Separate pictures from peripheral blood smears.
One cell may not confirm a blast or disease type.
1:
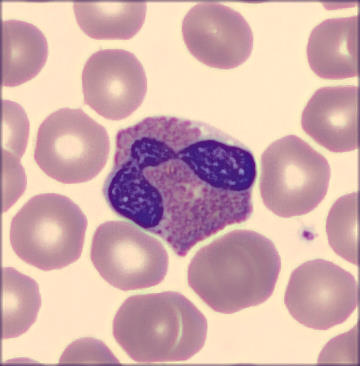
Eosinophil.
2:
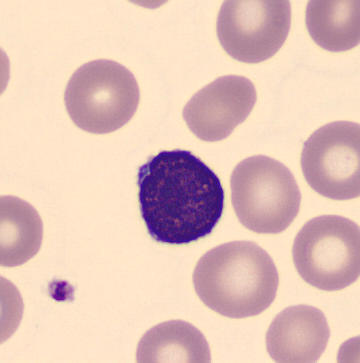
Chronic lymphocytic leukemia cell.